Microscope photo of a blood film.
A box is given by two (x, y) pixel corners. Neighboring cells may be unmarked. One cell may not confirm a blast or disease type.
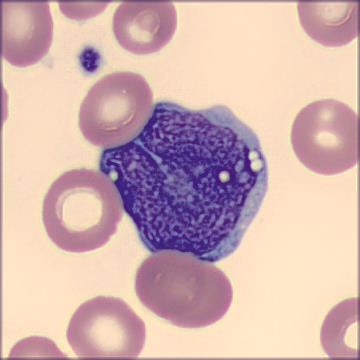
Undifferentiated blast: (97, 99)-(271, 264)